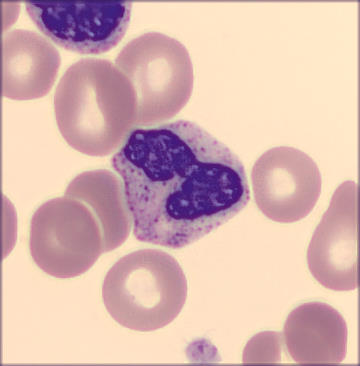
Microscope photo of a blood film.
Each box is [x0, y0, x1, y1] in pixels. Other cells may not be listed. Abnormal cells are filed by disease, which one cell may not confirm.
Neutrophil: [112, 119, 250, 249]